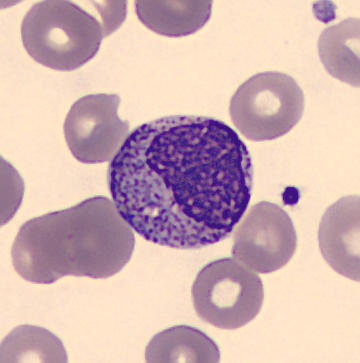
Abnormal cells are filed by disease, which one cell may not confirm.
Stained blood film.
This is a myelocyte.